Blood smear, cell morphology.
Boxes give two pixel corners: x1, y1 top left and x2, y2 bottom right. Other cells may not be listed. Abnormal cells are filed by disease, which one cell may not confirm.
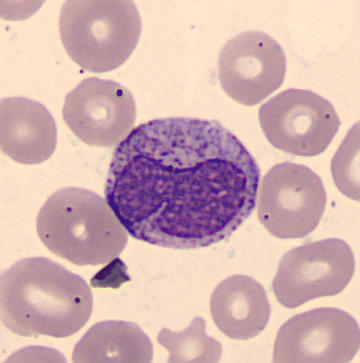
x1=103 y1=114 x2=261 y2=252: metamyelocyte